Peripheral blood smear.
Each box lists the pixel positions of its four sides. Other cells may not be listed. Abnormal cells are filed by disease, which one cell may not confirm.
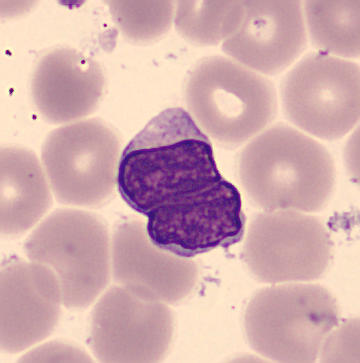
Sézary cell: left=115, top=106, right=242, bottom=271